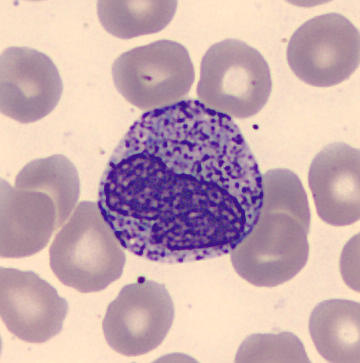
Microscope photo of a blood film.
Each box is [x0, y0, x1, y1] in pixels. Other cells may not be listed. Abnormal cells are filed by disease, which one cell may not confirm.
[95, 98, 266, 266]: metamyelocyte